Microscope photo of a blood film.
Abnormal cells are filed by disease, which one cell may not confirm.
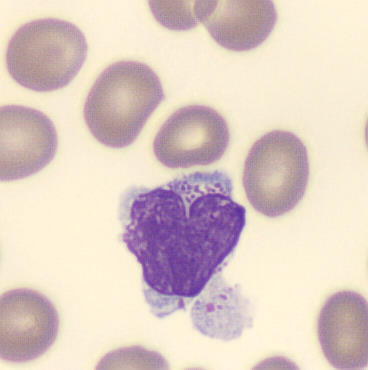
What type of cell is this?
The cell is a large granular lymphocyte.